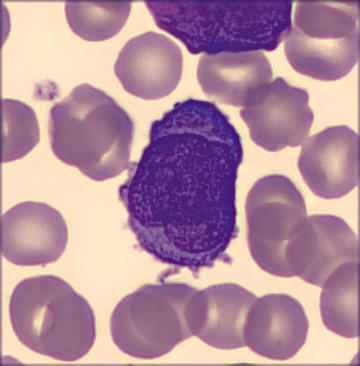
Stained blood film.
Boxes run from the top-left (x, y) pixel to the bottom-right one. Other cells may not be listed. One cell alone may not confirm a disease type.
Acute promyelocytic leukemia (AML-M3) cell: (118, 100) to (245, 272)
Acute promyelocytic leukemia (AML-M3) cell: (136, 0) to (290, 49)